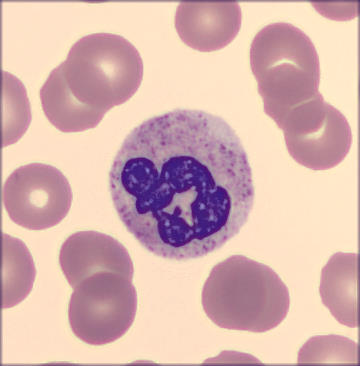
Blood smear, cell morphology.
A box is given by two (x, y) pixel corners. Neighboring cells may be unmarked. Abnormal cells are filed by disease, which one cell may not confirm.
Neutrophil: (108, 107)-(255, 263)